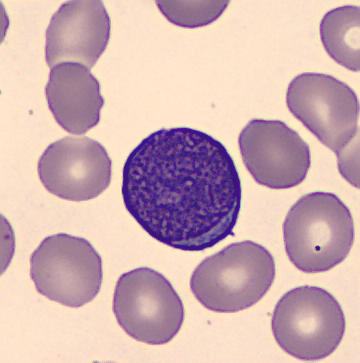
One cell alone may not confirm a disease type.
Blood smear, cell morphology.
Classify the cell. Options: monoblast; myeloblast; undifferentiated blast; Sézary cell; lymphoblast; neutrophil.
This is an undifferentiated blast.